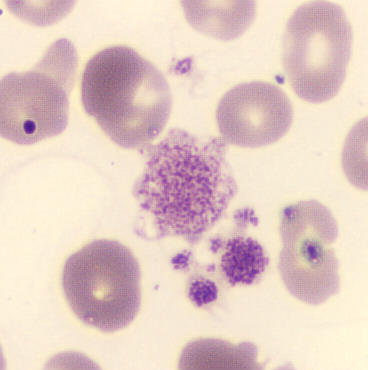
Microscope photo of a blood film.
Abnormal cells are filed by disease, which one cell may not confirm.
This is a giant platelet.